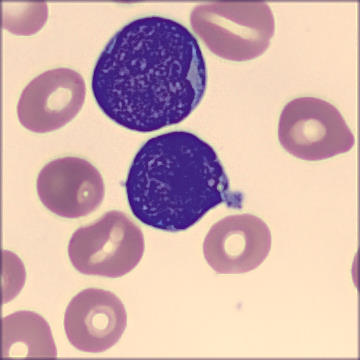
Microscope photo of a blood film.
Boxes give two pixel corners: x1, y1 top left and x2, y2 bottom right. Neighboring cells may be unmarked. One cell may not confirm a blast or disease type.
Lymphoblast: x1=90 y1=12 x2=208 y2=135
Lymphoblast: x1=124 y1=130 x2=229 y2=233